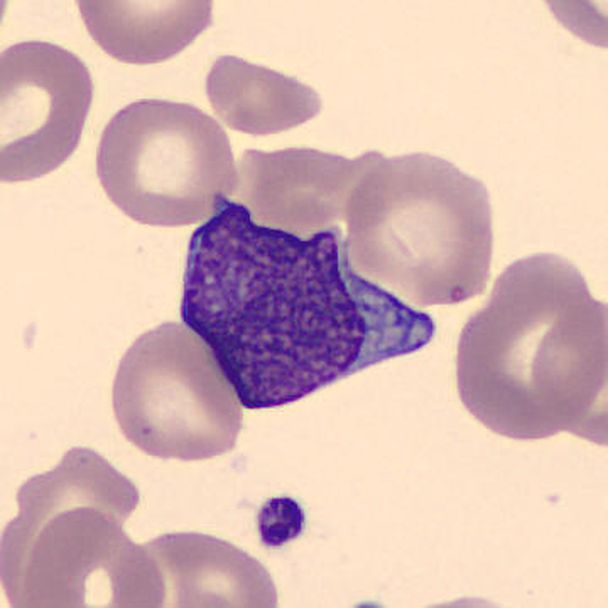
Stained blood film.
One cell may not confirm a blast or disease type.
Cell type: myeloblast.